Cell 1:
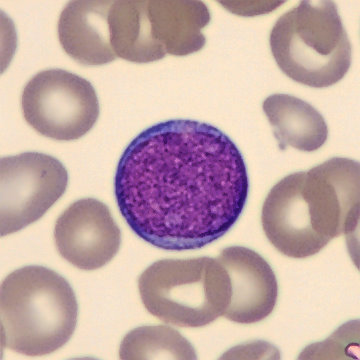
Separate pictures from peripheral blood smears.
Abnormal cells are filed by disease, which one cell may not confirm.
Undifferentiated blast.
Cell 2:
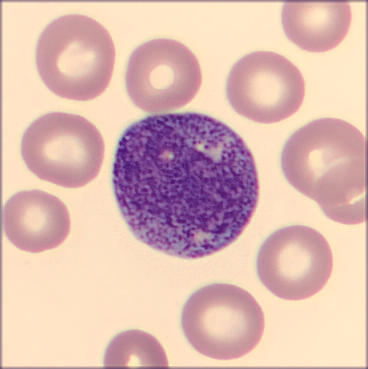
Myelocyte.
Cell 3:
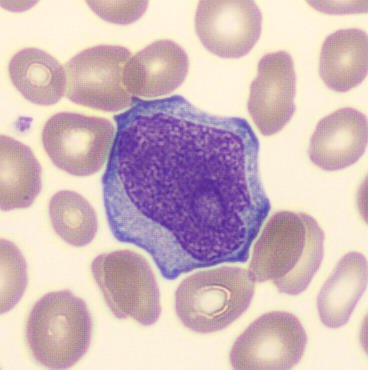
Monoblast.
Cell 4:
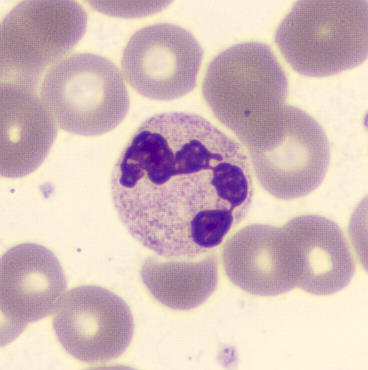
Neutrophil.
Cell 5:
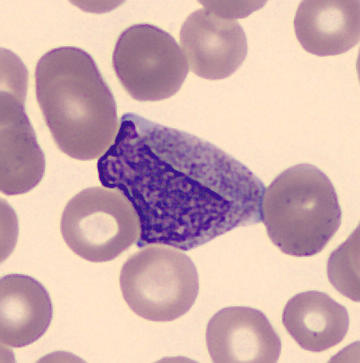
Myelocyte.
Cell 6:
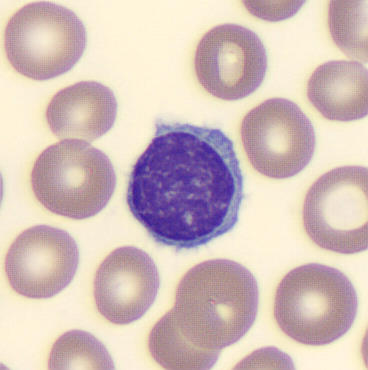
Chronic lymphocytic leukemia cell.
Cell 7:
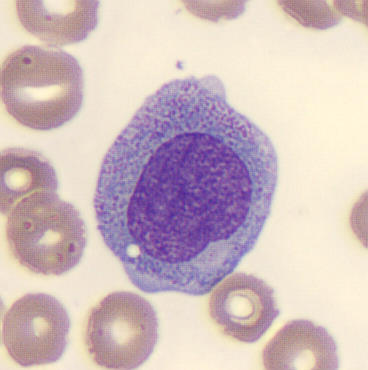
Monoblast.
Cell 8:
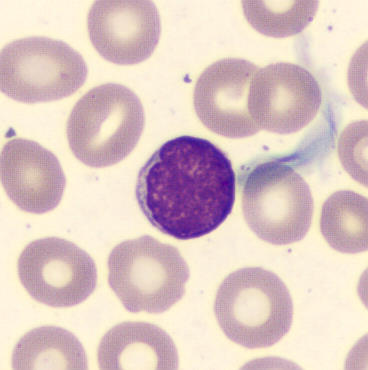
Mantle cell lymphoma cell.